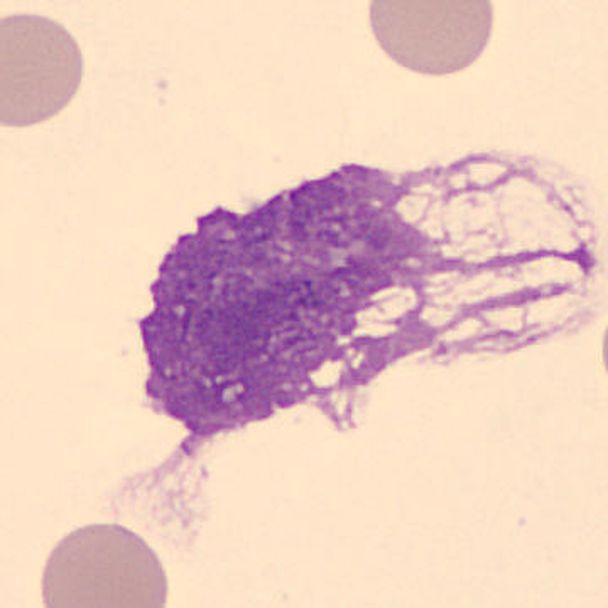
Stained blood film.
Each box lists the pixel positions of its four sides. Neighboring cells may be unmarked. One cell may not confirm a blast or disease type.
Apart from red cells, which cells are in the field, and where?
Lysed cell: left=142, top=151, right=601, bottom=457